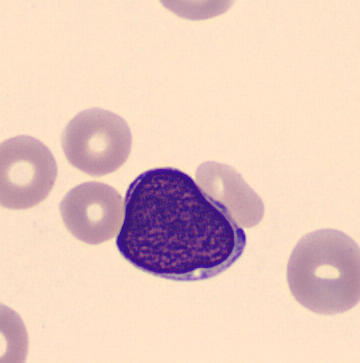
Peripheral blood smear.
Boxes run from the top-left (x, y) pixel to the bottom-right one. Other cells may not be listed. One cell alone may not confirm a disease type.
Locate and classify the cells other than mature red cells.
Lymphocyte: (114, 166) to (244, 283)